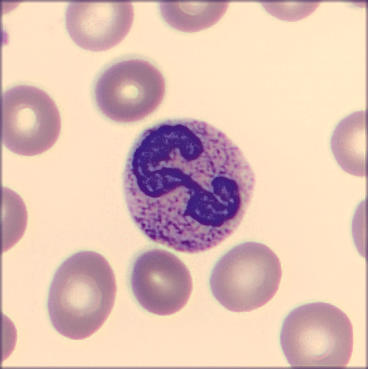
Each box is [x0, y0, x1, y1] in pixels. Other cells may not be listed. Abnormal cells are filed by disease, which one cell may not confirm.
Peripheral blood smear.
Neutrophil: [121, 115, 256, 256]